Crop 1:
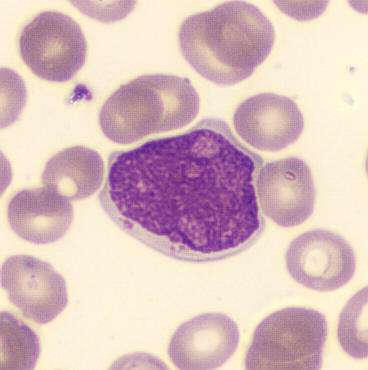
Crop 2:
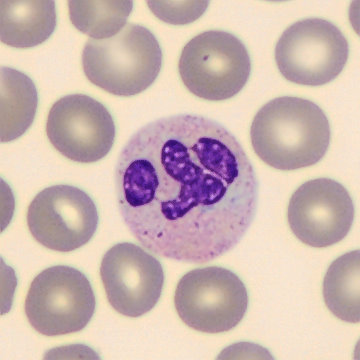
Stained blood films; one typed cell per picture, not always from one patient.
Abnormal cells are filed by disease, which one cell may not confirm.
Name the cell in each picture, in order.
Crop 1: lymphoblast
Crop 2: neutrophil